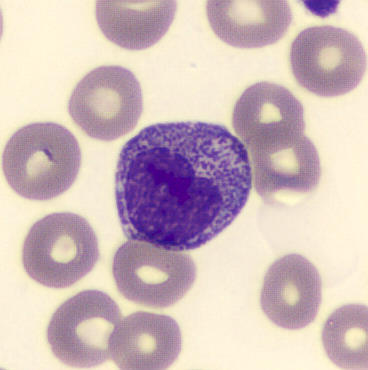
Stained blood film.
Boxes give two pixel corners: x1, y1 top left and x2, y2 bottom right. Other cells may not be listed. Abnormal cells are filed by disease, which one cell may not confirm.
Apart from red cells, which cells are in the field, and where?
Myelocyte: x1=110 y1=117 x2=253 y2=257